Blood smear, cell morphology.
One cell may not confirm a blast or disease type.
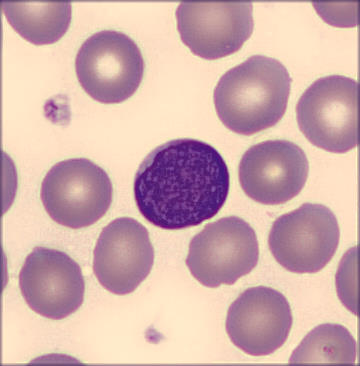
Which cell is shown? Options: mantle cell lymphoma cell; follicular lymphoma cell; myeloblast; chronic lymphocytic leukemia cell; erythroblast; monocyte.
Follicular lymphoma cell.